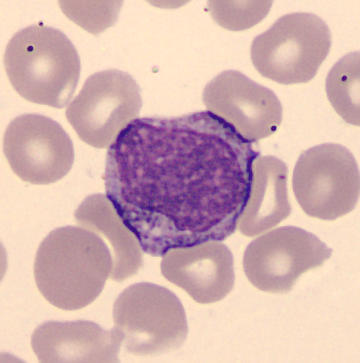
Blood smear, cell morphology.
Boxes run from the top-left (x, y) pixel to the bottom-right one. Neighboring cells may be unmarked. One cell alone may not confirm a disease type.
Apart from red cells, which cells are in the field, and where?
Myelocyte: (101, 109) to (254, 256)